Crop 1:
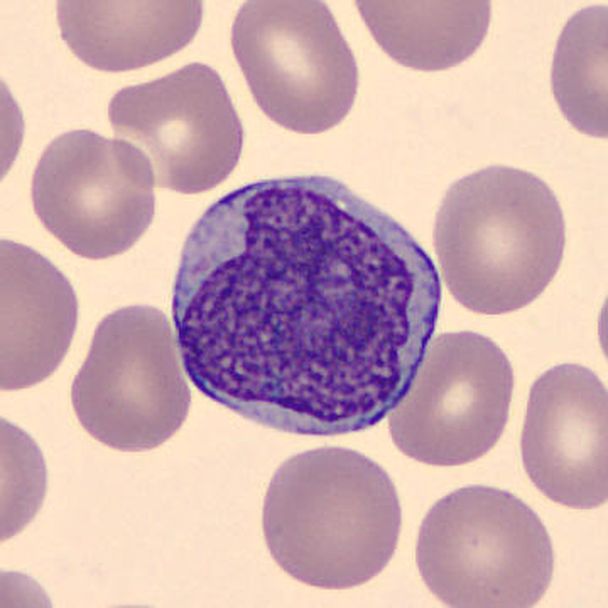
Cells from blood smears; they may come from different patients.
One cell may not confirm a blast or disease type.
Hyperbasophilic/activated lymphocyte.
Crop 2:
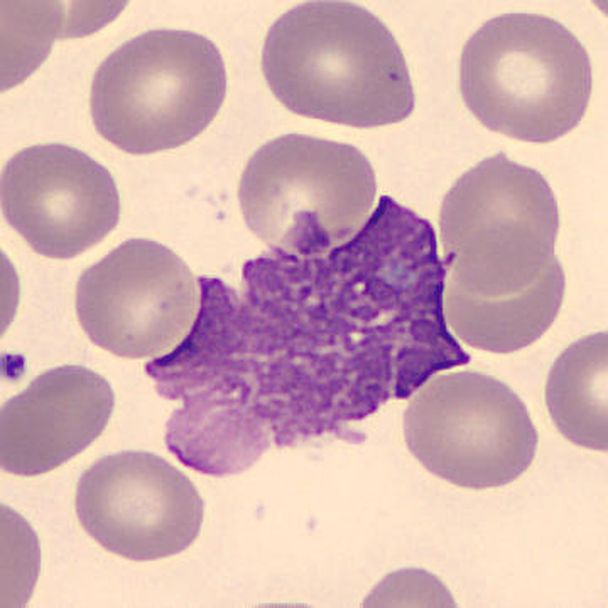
Lysed cell.